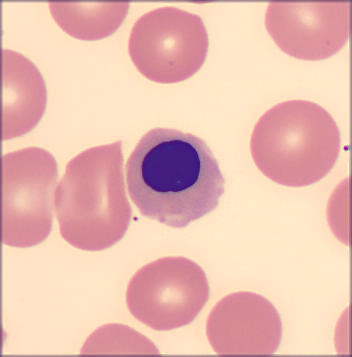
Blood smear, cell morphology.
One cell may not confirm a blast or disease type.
Classified as an erythroblast.